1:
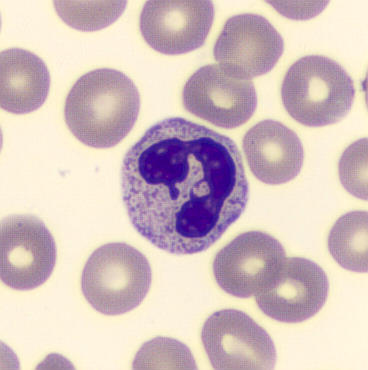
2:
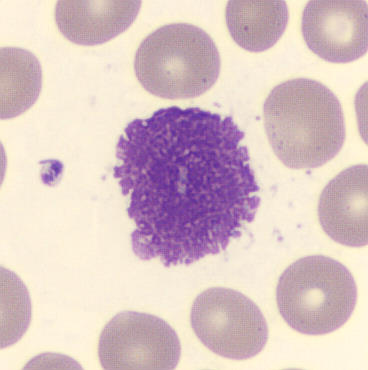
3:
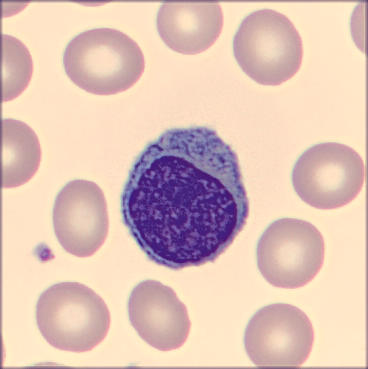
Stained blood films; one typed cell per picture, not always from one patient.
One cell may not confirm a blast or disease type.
1: neutrophil
2: lysed cell
3: chronic lymphocytic leukemia cell